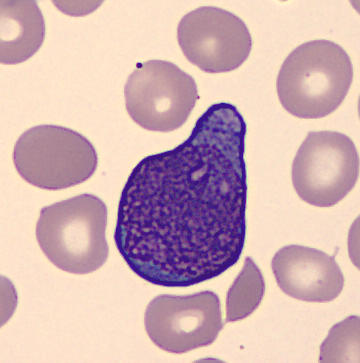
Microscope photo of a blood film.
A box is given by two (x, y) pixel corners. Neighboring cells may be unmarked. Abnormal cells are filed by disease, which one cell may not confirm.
Myeloblast: (112, 101)-(250, 291)